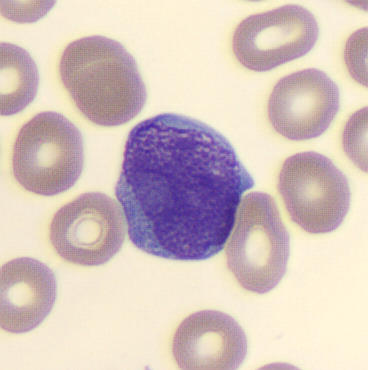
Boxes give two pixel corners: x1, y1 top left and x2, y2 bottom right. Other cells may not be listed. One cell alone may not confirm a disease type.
Peripheral blood smear.
x1=110 y1=110 x2=254 y2=264: myeloblast